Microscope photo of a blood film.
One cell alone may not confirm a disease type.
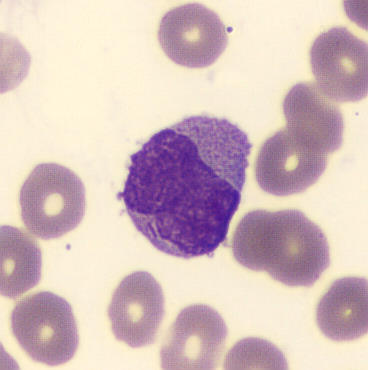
This is an acute promyelocytic leukemia (AML-M3) cell.